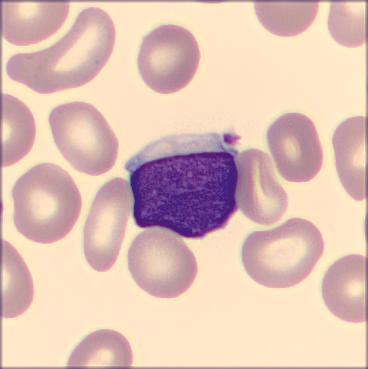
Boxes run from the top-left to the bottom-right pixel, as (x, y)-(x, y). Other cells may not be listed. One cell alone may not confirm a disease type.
Peripheral blood smear.
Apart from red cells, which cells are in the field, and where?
Chronic lymphocytic leukemia cell: (125, 128)-(241, 240)